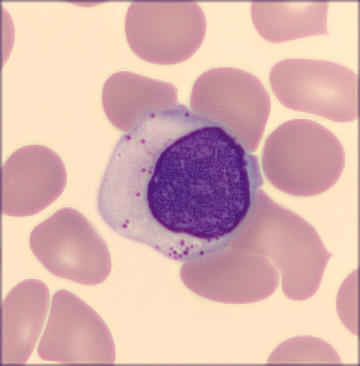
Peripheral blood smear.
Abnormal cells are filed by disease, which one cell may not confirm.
Cell type: large granular lymphocyte.